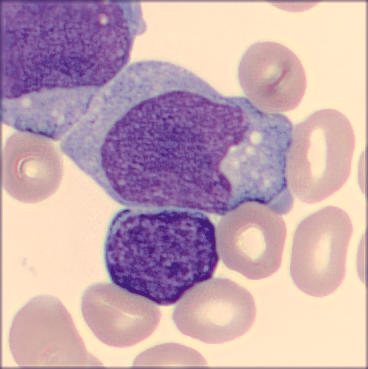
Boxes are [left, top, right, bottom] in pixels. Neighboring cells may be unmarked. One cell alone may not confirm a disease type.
Microscope photo of a blood film.
Lysed cell: [0, 0, 129, 158]
Monoblast: [65, 61, 295, 233]
Lymphocyte: [105, 201, 209, 293]
3 cells are marked: lysed cell (1), monoblast (1) and lymphocyte (1).